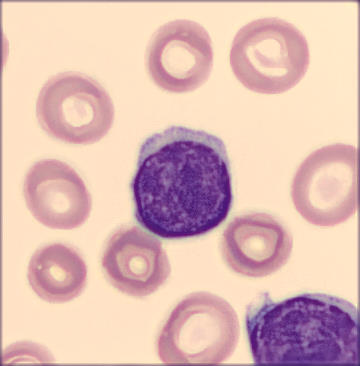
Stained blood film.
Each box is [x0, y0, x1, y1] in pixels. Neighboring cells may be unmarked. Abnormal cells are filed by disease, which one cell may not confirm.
[129, 123, 234, 239]: chronic lymphocytic leukemia cell